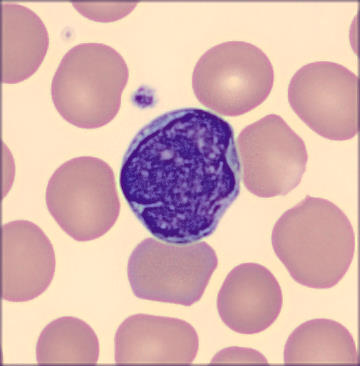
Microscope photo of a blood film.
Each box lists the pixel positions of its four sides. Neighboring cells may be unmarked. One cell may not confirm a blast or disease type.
Follicular lymphoma cell: left=118, top=105, right=240, bottom=244